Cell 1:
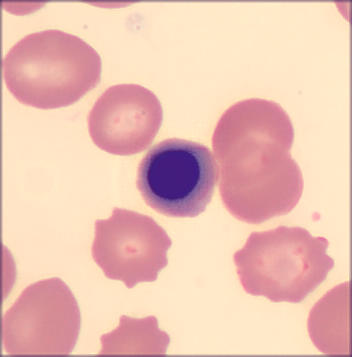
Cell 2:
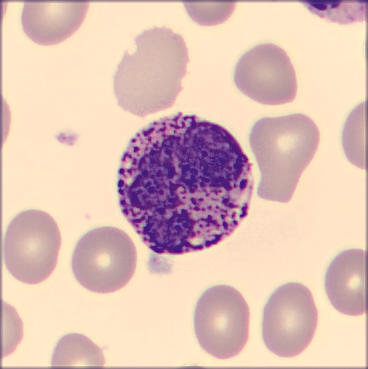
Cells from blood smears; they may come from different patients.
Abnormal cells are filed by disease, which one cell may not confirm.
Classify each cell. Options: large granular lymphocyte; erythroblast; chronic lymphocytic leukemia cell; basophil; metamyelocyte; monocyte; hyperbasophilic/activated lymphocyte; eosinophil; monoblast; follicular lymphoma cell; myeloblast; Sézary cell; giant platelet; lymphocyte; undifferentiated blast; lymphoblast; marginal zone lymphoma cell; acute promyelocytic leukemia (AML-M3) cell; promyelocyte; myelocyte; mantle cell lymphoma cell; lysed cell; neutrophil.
Cell 1: erythroblast
Cell 2: basophil